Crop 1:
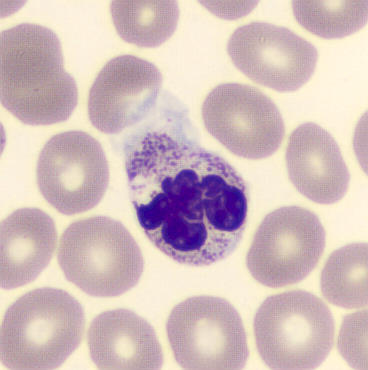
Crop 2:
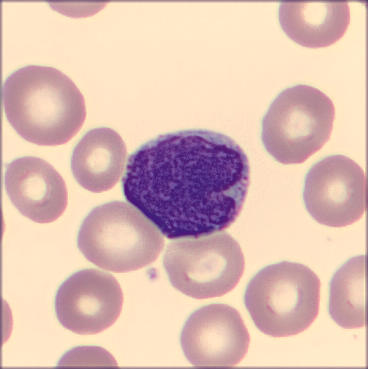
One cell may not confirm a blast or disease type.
Separate pictures from peripheral blood smears.
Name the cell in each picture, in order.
Crop 1: neutrophil
Crop 2: lymphoblast